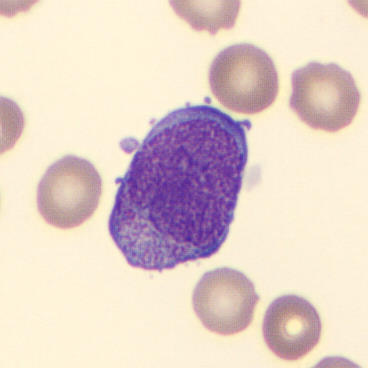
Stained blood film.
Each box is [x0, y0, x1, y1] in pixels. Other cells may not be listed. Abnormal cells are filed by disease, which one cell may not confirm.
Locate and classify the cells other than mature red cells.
Acute promyelocytic leukemia (AML-M3) cell: [105, 100, 253, 275]